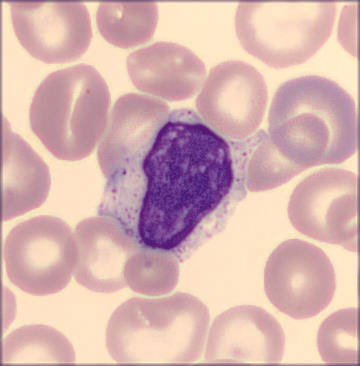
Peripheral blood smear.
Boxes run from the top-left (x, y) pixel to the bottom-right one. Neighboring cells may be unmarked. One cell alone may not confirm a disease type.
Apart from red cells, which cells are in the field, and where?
Large granular lymphocyte: (98, 107) to (247, 262)